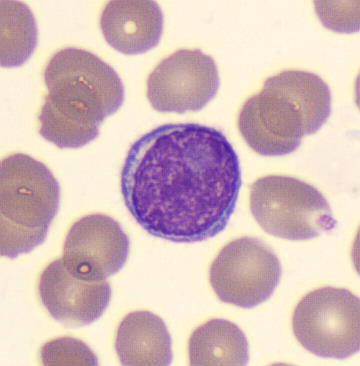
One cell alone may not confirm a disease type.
Peripheral blood smear.
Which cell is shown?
This is a mantle cell lymphoma cell.